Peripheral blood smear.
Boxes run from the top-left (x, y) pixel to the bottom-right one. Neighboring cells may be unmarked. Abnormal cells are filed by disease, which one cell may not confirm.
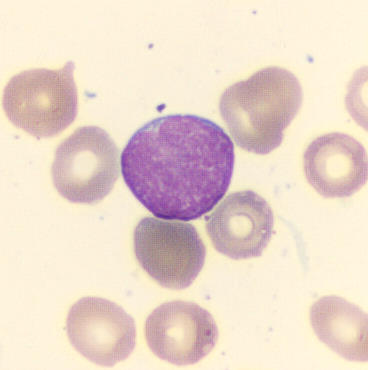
Lymphoblast: (120, 110) to (236, 223)